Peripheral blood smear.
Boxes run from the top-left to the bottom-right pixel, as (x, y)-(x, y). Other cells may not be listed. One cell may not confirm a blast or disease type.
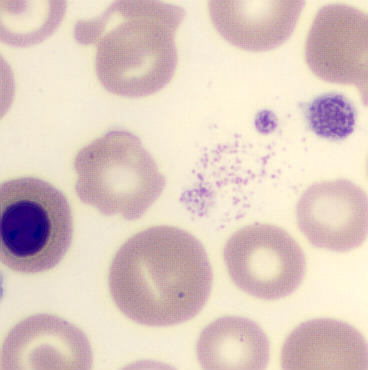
(288, 63)-(363, 165): giant platelet